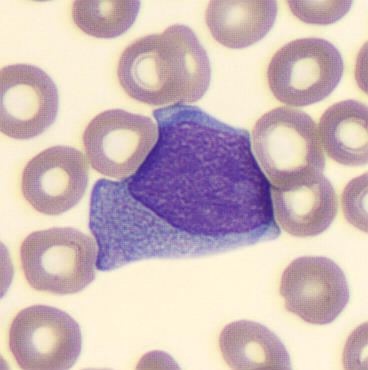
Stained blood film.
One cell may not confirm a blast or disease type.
Myeloblast.